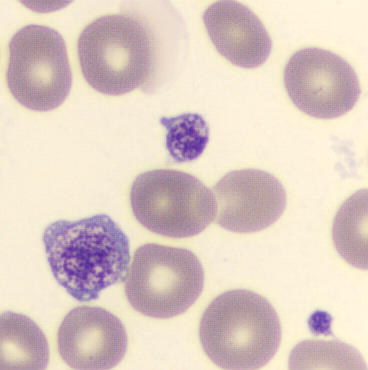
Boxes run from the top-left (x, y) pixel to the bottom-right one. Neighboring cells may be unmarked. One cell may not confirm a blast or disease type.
Microscope photo of a blood film.
Giant platelet: (40, 211) to (130, 300)